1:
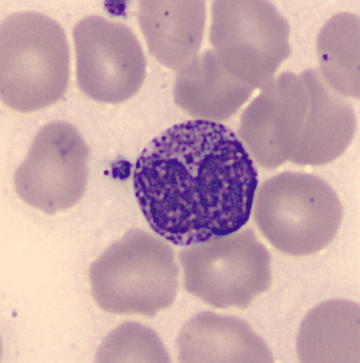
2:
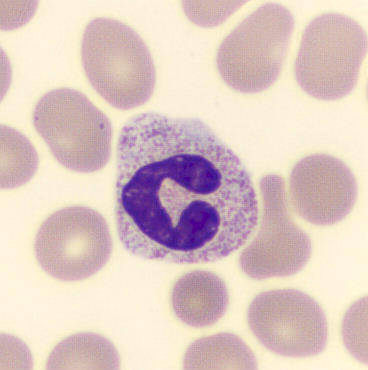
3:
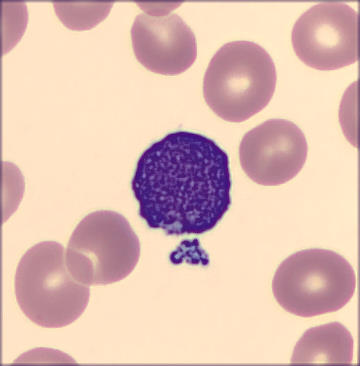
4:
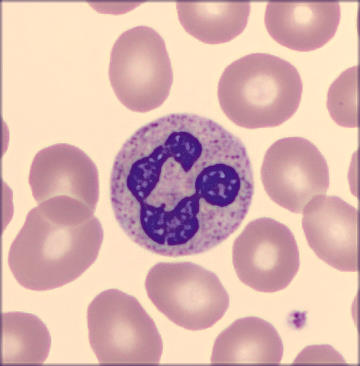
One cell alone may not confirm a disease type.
Separate pictures from peripheral blood smears.
1: metamyelocyte
2: neutrophil
3: lymphoblast
4: neutrophil